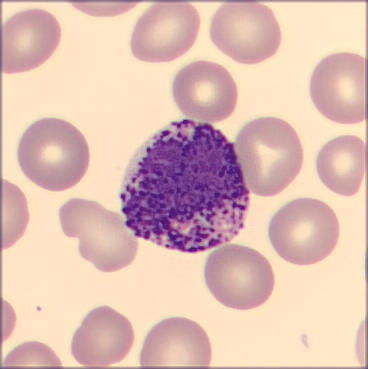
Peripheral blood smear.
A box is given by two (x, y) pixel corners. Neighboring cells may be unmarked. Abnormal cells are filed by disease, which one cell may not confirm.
Basophil: (117, 118)-(251, 256)